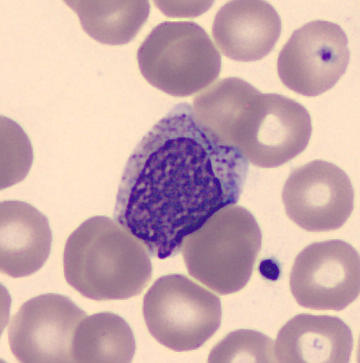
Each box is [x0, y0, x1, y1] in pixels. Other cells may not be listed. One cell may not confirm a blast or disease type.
Microscope photo of a blood film.
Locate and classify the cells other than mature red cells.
Myelocyte: [113, 100, 246, 259]